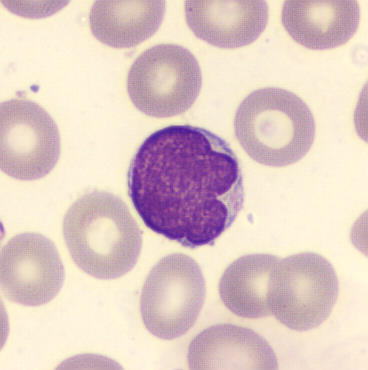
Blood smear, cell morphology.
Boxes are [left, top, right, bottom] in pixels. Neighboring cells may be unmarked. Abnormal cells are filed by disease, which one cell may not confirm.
Mantle cell lymphoma cell: [126, 122, 246, 249]